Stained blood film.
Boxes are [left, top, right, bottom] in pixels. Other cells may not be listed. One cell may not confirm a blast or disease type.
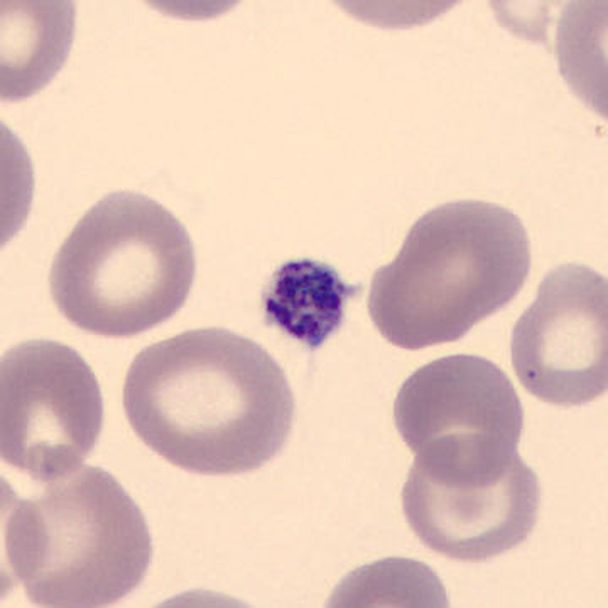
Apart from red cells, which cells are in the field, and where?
Giant platelet: [270, 245, 342, 377]